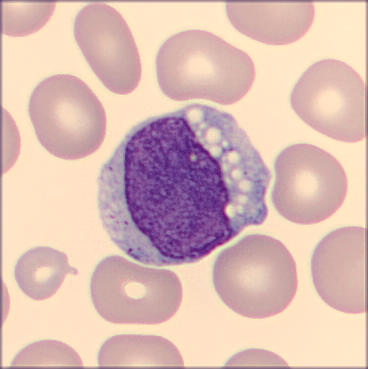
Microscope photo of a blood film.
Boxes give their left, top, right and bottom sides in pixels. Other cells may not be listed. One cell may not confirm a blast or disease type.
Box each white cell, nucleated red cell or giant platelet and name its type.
Monocyte: left=96, top=103, right=267, bottom=268